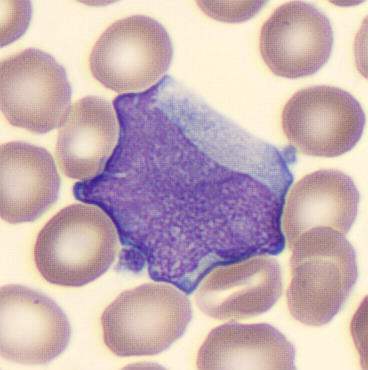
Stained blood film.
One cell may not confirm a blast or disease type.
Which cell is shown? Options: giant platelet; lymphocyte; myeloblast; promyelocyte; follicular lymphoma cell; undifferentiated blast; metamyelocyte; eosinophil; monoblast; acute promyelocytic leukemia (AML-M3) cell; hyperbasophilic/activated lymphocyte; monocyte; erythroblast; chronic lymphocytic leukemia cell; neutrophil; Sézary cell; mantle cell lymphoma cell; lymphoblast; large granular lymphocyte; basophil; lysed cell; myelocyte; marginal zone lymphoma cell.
Undifferentiated blast.